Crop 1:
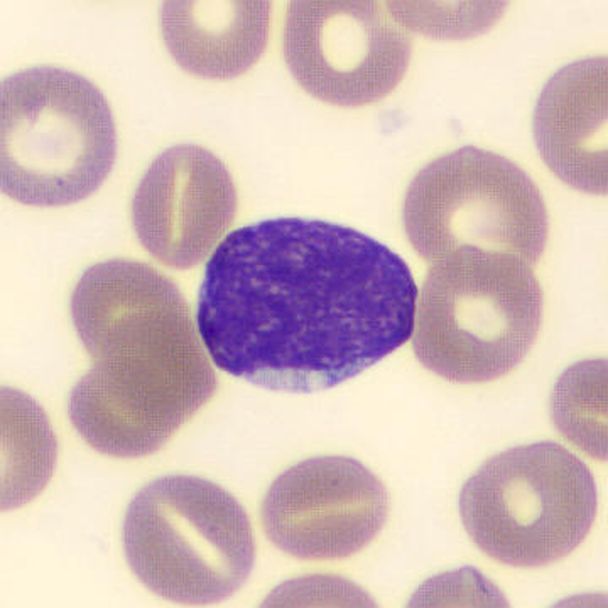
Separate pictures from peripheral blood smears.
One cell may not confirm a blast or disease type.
Undifferentiated blast.
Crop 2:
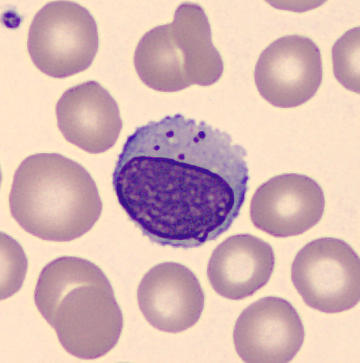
Large granular lymphocyte.
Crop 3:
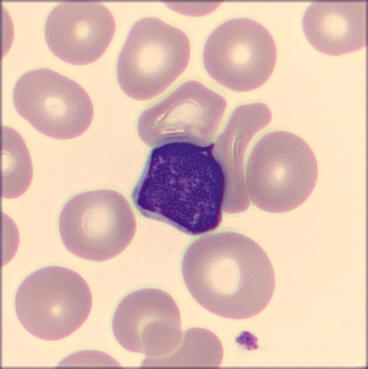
Chronic lymphocytic leukemia cell.
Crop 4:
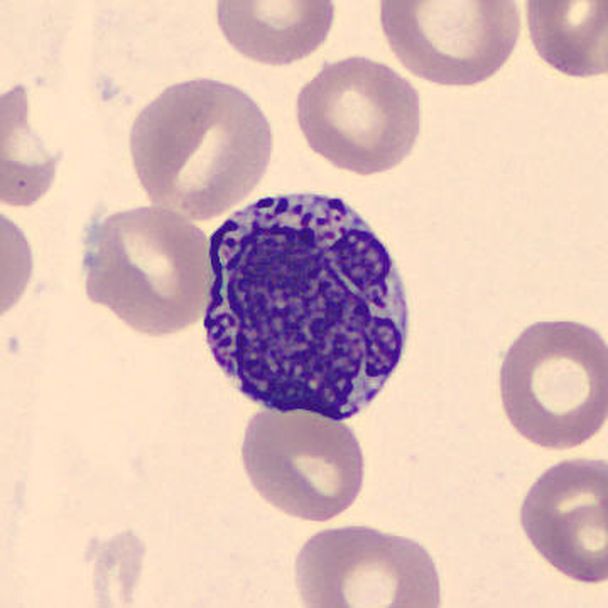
Basophil.